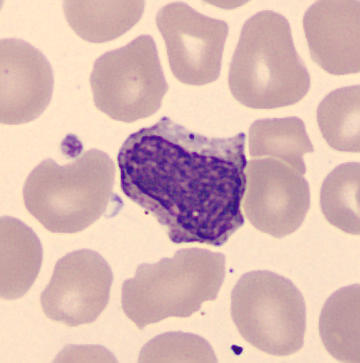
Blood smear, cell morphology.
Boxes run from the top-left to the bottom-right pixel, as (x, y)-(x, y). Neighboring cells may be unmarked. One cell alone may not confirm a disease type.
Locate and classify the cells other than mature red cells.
Myelocyte: (116, 115)-(250, 250)